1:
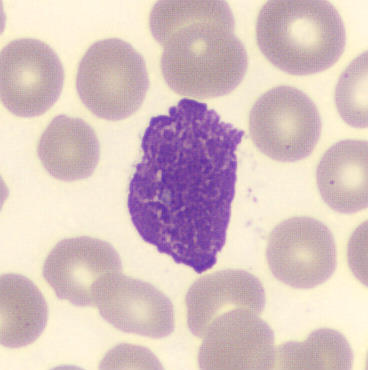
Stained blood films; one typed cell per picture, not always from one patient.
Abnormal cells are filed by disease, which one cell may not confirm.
Lysed cell.
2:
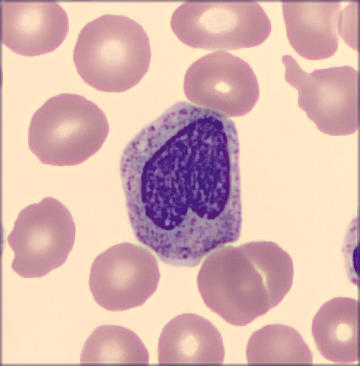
Metamyelocyte.